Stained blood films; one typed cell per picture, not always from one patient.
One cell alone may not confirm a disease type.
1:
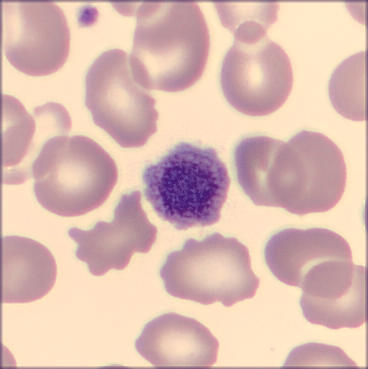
Erythroblast.
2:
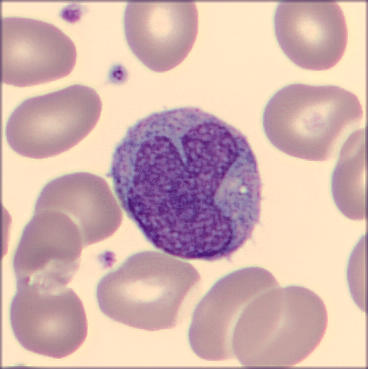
Monocyte.
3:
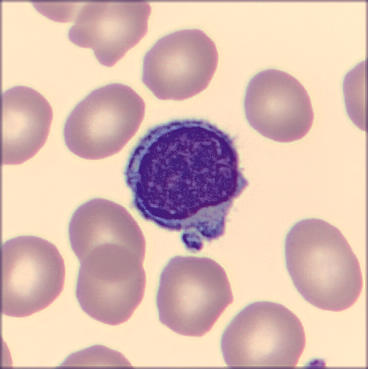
Lymphocyte.
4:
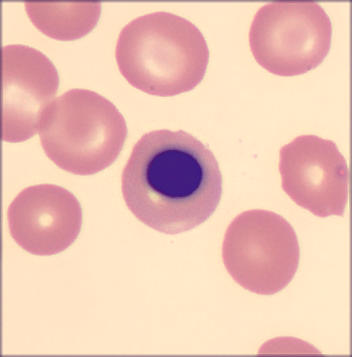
Erythroblast.
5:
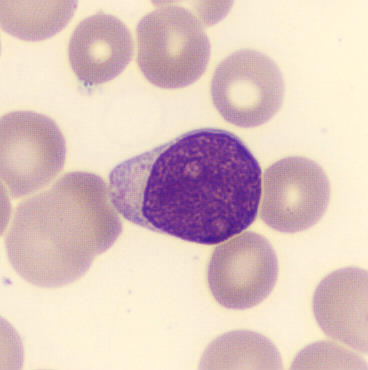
Undifferentiated blast.
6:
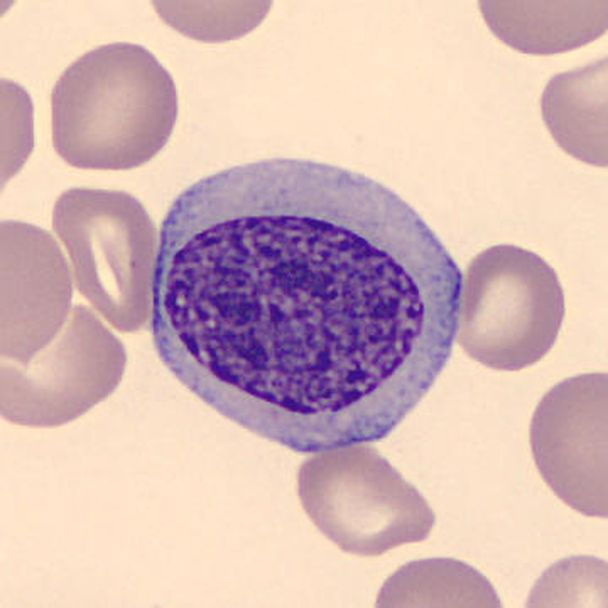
Monoblast.